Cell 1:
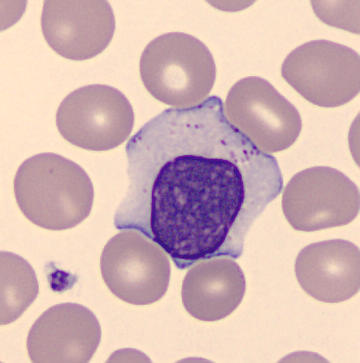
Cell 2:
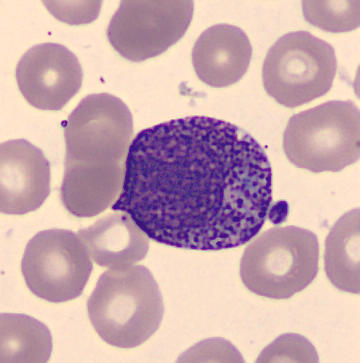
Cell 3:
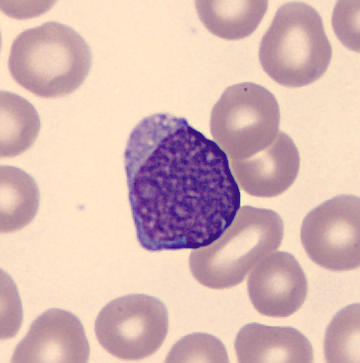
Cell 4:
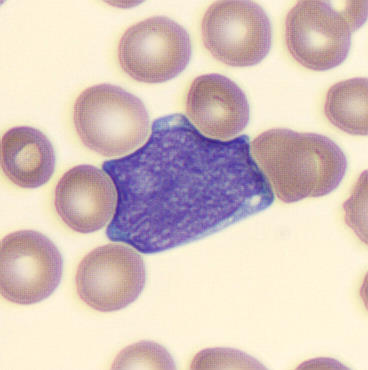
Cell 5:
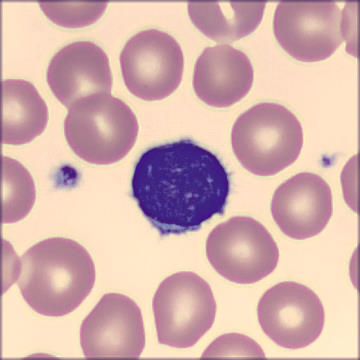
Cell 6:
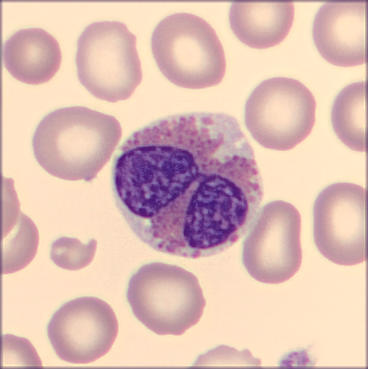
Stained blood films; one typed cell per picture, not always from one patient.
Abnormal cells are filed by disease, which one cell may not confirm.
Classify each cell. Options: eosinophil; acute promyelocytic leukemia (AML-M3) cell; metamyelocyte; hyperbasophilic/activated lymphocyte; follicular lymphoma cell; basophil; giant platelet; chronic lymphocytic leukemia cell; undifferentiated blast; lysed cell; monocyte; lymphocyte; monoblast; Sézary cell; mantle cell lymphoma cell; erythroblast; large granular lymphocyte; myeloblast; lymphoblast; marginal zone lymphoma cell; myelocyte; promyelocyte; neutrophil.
Cell 1: large granular lymphocyte
Cell 2: promyelocyte
Cell 3: lymphoblast
Cell 4: lymphoblast
Cell 5: chronic lymphocytic leukemia cell
Cell 6: eosinophil